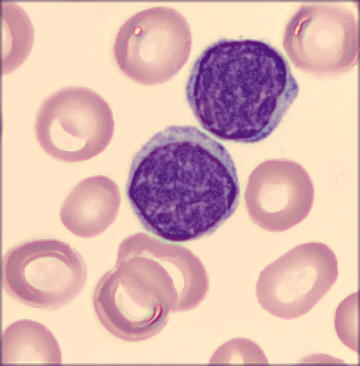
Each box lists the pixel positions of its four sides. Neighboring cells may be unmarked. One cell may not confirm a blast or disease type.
Microscope photo of a blood film.
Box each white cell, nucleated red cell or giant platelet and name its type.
Chronic lymphocytic leukemia cell: left=124, top=123, right=240, bottom=242
Chronic lymphocytic leukemia cell: left=185, top=36, right=298, bottom=144